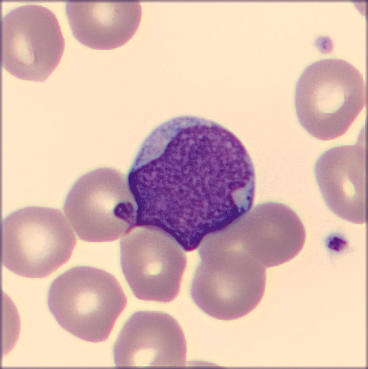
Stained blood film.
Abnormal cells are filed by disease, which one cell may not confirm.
Lymphoblast.